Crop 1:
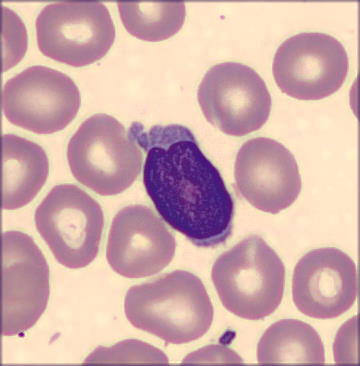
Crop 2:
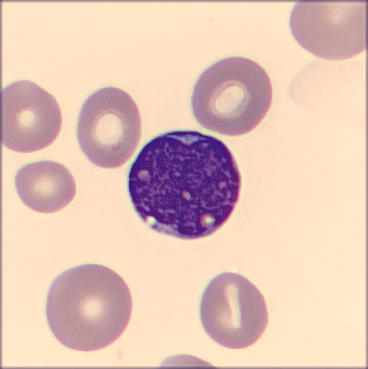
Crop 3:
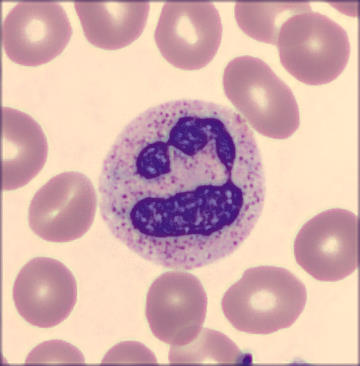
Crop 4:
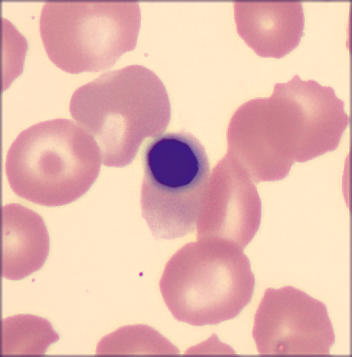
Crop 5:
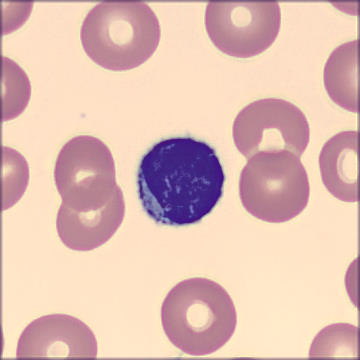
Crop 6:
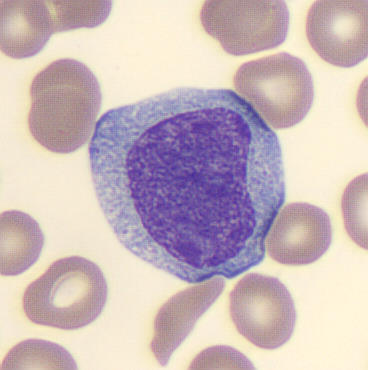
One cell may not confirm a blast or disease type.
Separate pictures from peripheral blood smears.
Crop 1: Sézary cell
Crop 2: lymphoblast
Crop 3: neutrophil
Crop 4: erythroblast
Crop 5: chronic lymphocytic leukemia cell
Crop 6: monoblast